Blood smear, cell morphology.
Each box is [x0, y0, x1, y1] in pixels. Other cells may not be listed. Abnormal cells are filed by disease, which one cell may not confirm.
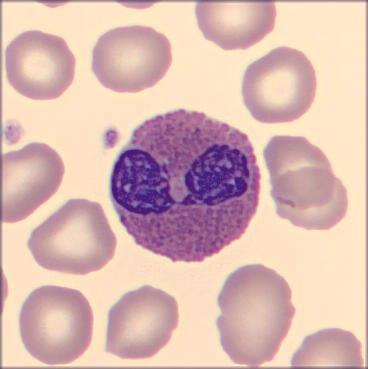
Eosinophil: [107, 108, 262, 264]